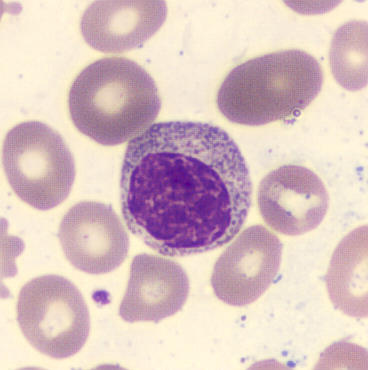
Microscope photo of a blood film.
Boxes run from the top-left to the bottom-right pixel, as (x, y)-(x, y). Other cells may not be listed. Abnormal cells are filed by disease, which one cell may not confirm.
(117, 118)-(254, 259): myelocyte